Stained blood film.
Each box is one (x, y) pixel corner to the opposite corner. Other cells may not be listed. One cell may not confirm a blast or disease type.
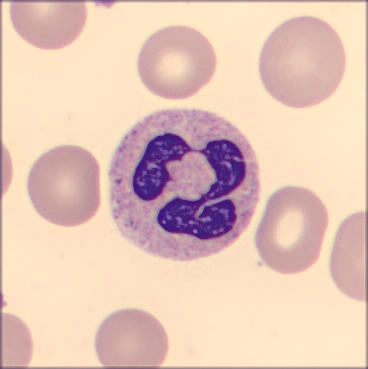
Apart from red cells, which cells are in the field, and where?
Neutrophil: (105, 105) to (260, 261)